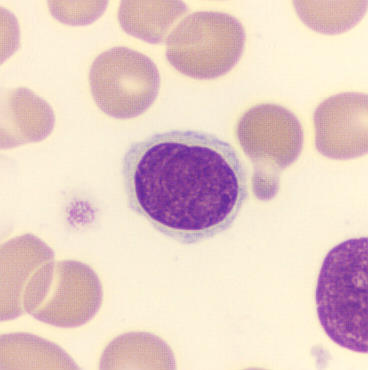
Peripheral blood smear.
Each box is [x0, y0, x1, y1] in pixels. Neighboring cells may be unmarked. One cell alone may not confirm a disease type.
[122, 126, 248, 245]: Sézary cell